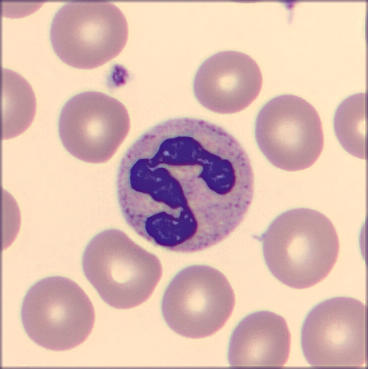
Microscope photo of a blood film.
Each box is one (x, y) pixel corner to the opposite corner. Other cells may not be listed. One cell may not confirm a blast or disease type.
Neutrophil: (115, 116) to (255, 255)